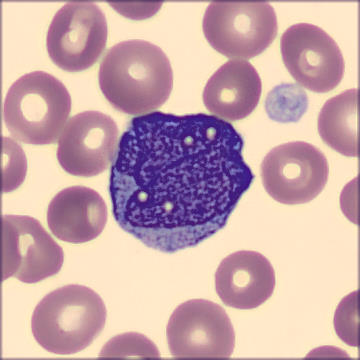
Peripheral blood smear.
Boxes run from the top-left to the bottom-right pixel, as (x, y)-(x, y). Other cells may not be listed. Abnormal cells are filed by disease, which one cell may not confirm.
Acute promyelocytic leukemia (AML-M3) cell: (106, 109)-(254, 254)